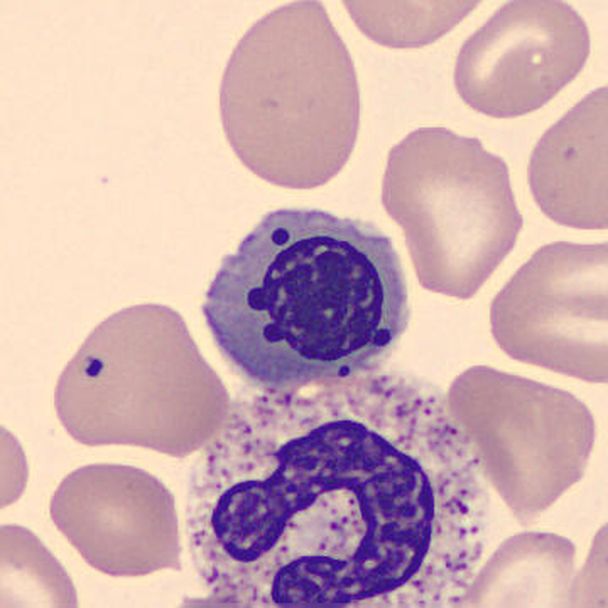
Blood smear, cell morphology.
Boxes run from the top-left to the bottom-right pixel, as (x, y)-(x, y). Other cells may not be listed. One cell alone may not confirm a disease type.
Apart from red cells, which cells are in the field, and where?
Neutrophil: (187, 367)-(489, 608)
Erythroblast: (190, 184)-(406, 368)